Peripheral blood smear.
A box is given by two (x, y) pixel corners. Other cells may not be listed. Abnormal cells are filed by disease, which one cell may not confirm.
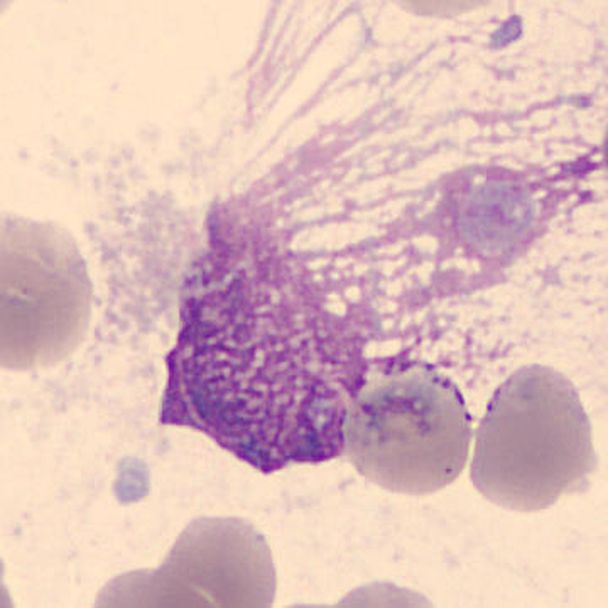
Lysed cell: (110, 18)-(601, 476)